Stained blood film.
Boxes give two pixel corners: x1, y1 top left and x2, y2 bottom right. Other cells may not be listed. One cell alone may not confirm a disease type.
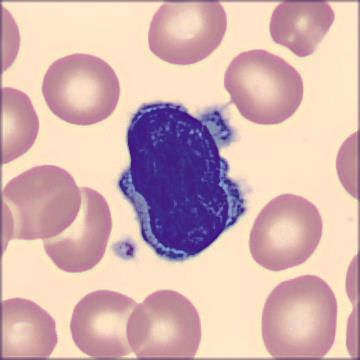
Sézary cell: x1=119 y1=99 x2=248 y2=261